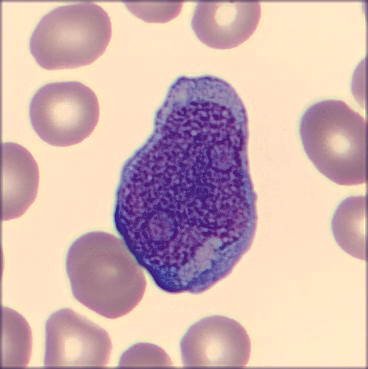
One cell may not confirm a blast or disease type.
Microscope photo of a blood film.
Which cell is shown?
The cell is a myeloblast.